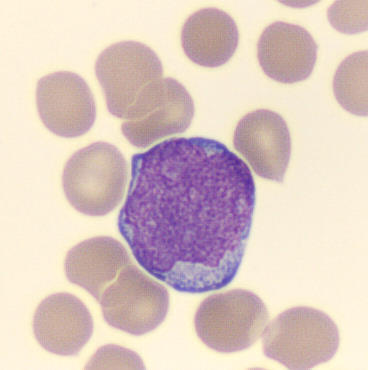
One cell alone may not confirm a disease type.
Microscope photo of a blood film.
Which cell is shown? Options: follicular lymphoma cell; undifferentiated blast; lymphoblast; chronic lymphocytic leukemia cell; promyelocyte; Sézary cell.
The cell is an undifferentiated blast.